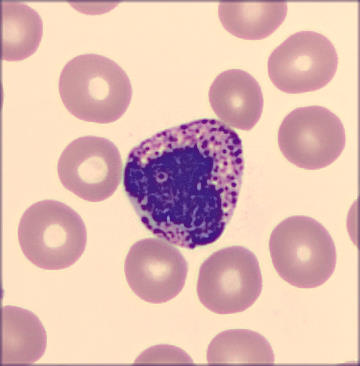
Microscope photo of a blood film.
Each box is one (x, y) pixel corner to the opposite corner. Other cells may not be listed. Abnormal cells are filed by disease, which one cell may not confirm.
Basophil: (121, 117) to (245, 249)